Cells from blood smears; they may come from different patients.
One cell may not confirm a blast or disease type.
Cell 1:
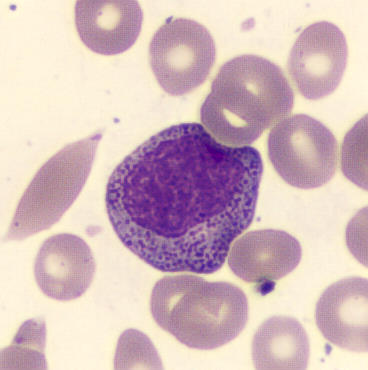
Promyelocyte.
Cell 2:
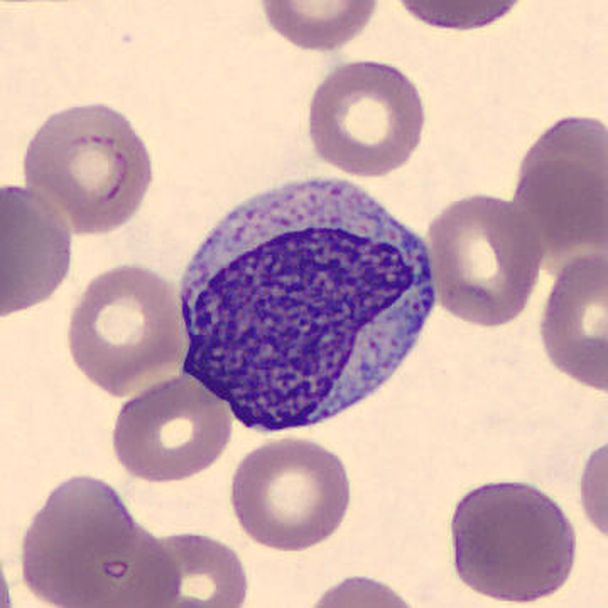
Myelocyte.
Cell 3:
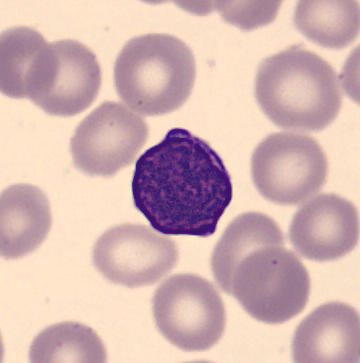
Sézary cell.